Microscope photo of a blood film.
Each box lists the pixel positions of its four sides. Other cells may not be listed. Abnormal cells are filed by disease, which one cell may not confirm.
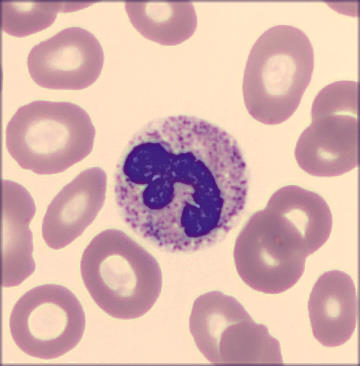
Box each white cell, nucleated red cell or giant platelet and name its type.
Neutrophil: left=113, top=113, right=251, bottom=256